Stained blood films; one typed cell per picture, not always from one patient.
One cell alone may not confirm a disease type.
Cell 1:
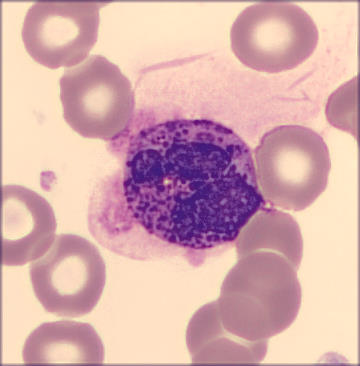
Basophil.
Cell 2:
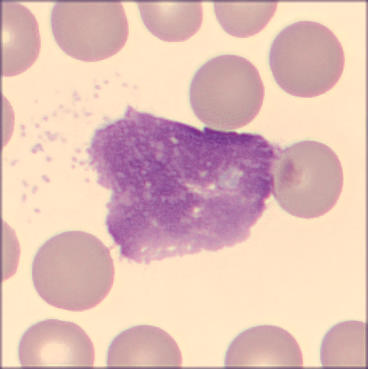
Lysed cell.